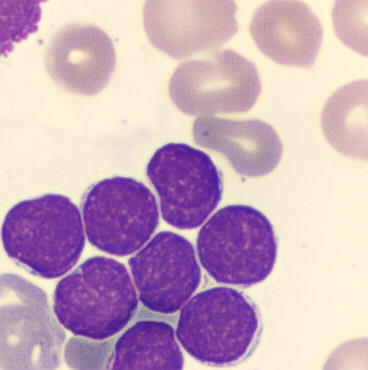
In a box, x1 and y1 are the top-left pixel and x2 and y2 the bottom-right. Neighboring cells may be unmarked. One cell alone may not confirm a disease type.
Blood smear, cell morphology.
7 cells are marked: follicular lymphoma cell (7).
Follicular lymphoma cell: x1=1 y1=190 x2=84 y2=278
Follicular lymphoma cell: x1=49 y1=263 x2=119 y2=321
Follicular lymphoma cell: x1=80 y1=174 x2=160 y2=256
Follicular lymphoma cell: x1=127 y1=227 x2=183 y2=311
Follicular lymphoma cell: x1=144 y1=141 x2=224 y2=227
Follicular lymphoma cell: x1=175 y1=285 x2=264 y2=367
Follicular lymphoma cell: x1=195 y1=204 x2=277 y2=286